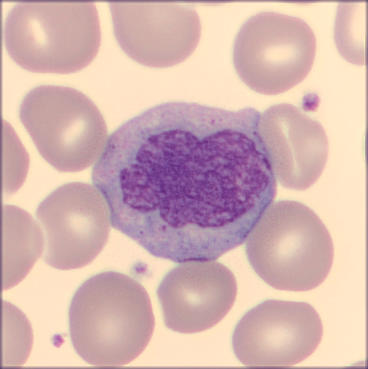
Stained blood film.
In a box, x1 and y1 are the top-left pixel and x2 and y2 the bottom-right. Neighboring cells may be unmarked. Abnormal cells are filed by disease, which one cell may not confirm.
x1=91 y1=98 x2=279 y2=264: monocyte